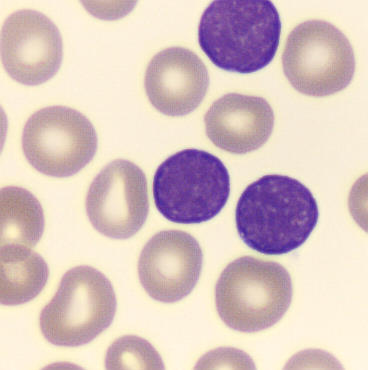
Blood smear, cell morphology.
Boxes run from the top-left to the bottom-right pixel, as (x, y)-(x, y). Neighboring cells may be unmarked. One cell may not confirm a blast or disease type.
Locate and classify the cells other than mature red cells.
Follicular lymphoma cell: (150, 146)-(231, 225)
Follicular lymphoma cell: (184, 0)-(283, 82)
Follicular lymphoma cell: (234, 172)-(320, 256)
3 cells are marked: follicular lymphoma cell (3).